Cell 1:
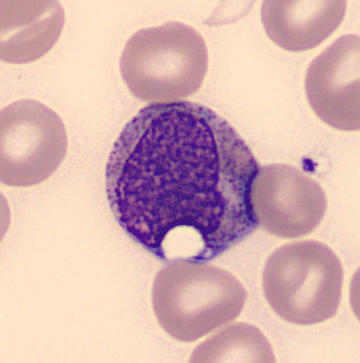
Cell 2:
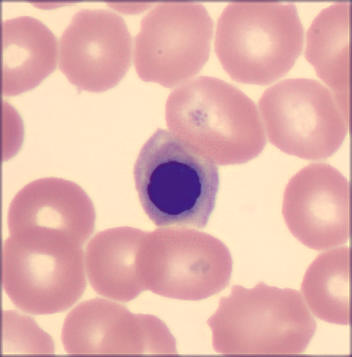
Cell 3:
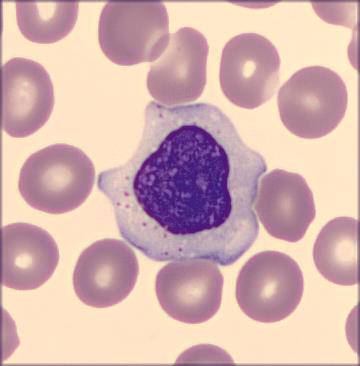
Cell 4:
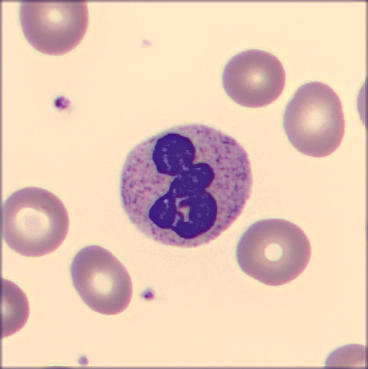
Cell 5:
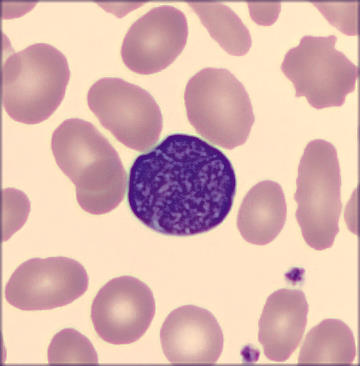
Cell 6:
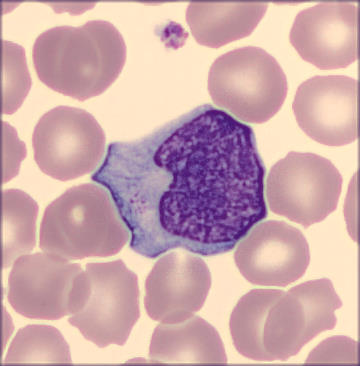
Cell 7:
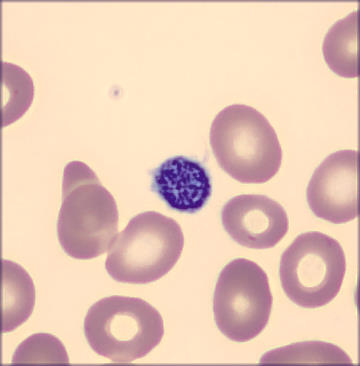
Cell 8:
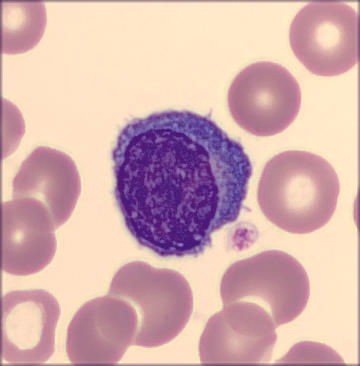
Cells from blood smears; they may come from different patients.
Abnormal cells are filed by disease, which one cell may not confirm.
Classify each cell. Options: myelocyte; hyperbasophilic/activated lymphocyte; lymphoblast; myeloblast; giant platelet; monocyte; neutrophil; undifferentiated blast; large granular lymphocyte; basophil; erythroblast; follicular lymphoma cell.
Cell 1: myelocyte
Cell 2: erythroblast
Cell 3: large granular lymphocyte
Cell 4: neutrophil
Cell 5: lymphoblast
Cell 6: hyperbasophilic/activated lymphocyte
Cell 7: giant platelet
Cell 8: hyperbasophilic/activated lymphocyte